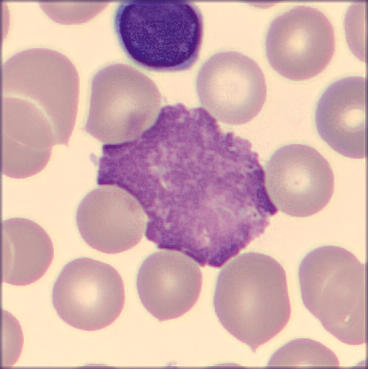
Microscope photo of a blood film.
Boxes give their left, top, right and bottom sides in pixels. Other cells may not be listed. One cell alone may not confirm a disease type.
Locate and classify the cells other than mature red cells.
Lysed cell: left=97, top=103, right=277, bottom=268
Marginal zone lymphoma cell: left=100, top=3, right=214, bottom=63